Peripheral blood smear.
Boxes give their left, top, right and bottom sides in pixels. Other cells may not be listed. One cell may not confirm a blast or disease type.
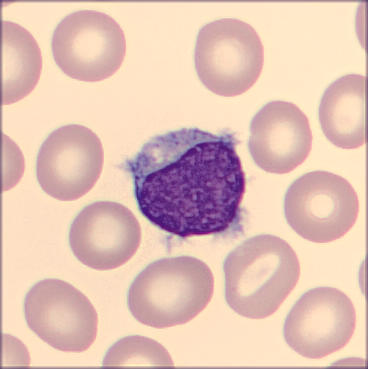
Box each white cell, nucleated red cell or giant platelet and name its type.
Marginal zone lymphoma cell: left=129, top=124, right=246, bottom=243